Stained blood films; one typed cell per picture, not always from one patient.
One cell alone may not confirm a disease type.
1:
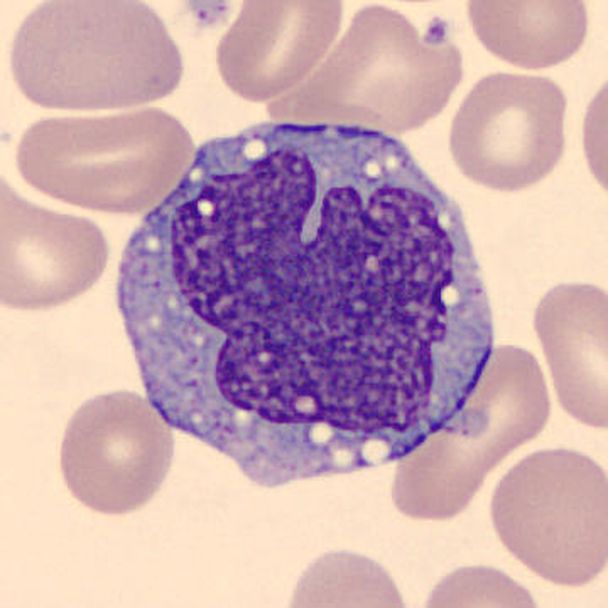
Monocyte.
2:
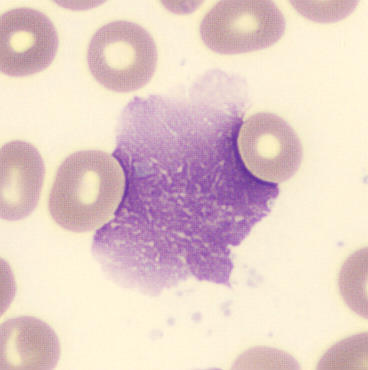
Lysed cell.